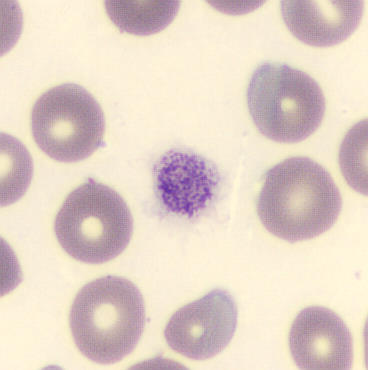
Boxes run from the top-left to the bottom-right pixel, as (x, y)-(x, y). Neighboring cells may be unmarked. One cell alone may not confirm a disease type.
Microscope photo of a blood film.
Giant platelet: (151, 146)-(226, 226)